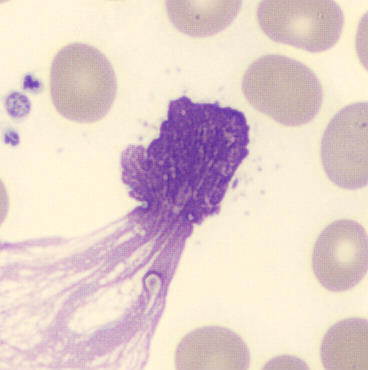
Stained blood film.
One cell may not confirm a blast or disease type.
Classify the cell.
Lysed cell.